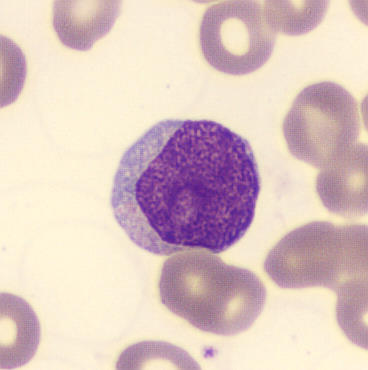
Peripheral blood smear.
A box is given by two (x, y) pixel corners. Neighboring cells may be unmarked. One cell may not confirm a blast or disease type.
Undifferentiated blast or myeloblast (labeled differently on repeated readings): (109, 115)-(263, 259)